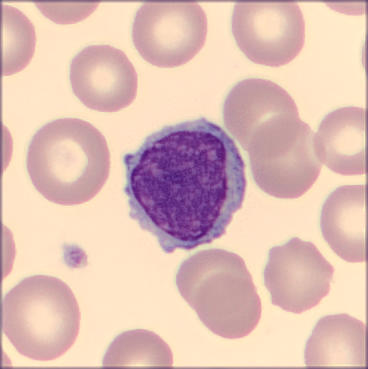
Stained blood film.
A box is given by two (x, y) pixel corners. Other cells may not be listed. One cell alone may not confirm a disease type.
Lymphocyte: (121, 117)-(247, 253)